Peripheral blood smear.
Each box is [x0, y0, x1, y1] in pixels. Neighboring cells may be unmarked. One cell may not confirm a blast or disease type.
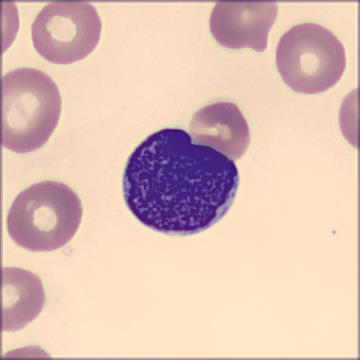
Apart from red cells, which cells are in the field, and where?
Undifferentiated blast: [121, 124, 242, 236]